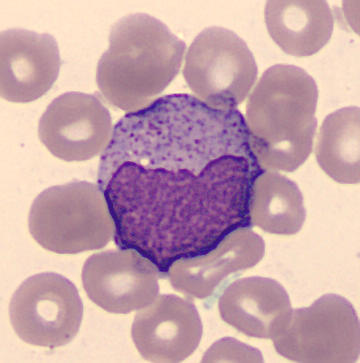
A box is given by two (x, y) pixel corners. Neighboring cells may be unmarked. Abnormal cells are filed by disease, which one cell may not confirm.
Stained blood film.
Promyelocyte: (94, 89)-(264, 295)